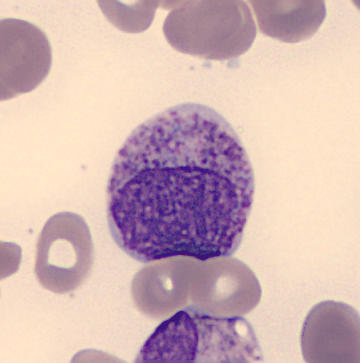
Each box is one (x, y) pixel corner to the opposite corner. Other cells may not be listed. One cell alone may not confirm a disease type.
Microscope photo of a blood film.
Promyelocyte: (103, 102) to (258, 267)